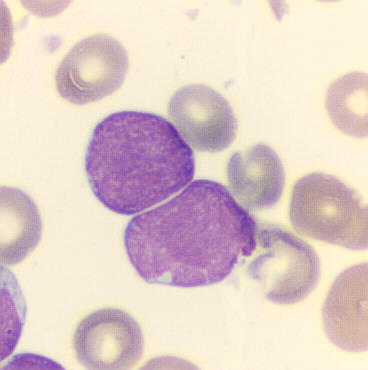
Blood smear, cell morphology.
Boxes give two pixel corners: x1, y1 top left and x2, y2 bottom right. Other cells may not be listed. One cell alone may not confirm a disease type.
Lymphoblast: x1=82 y1=106 x2=195 y2=215
Lymphoblast: x1=121 y1=176 x2=258 y2=290